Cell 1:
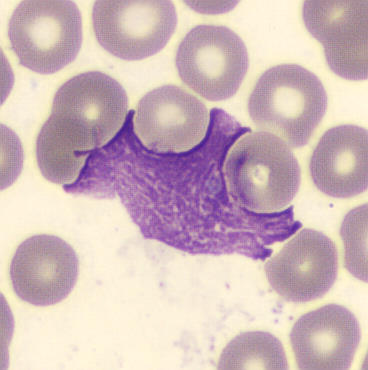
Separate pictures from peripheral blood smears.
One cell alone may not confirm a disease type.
Lysed cell.
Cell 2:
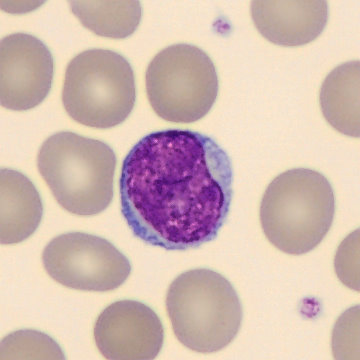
Chronic lymphocytic leukemia cell.
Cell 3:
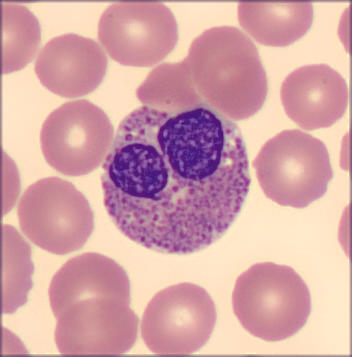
Eosinophil.
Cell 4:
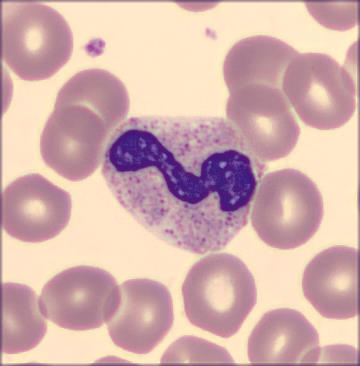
Neutrophil.